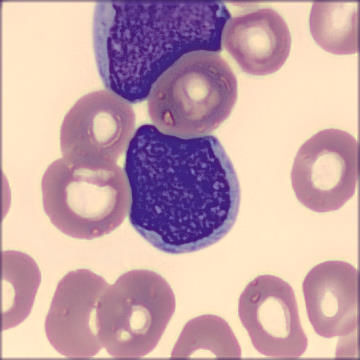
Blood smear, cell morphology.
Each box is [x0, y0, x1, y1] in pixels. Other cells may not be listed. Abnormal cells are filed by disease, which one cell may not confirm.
[94, 0, 220, 90]: lymphocyte
[123, 120, 241, 256]: undifferentiated blast